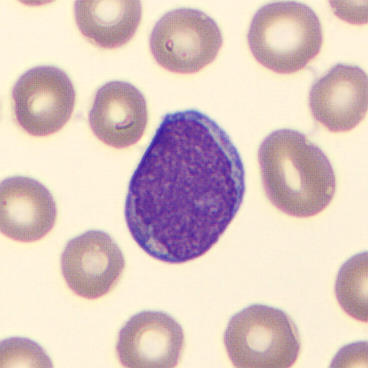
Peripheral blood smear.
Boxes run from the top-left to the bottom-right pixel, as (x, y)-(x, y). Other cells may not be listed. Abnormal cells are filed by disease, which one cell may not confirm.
Myeloblast: (121, 106)-(252, 268)